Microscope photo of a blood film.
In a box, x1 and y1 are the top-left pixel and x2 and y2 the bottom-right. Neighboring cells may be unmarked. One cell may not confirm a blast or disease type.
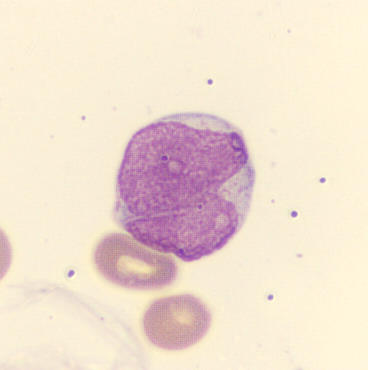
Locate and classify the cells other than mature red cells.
Acute promyelocytic leukemia (AML-M3) cell: x1=111 y1=110 x2=258 y2=264